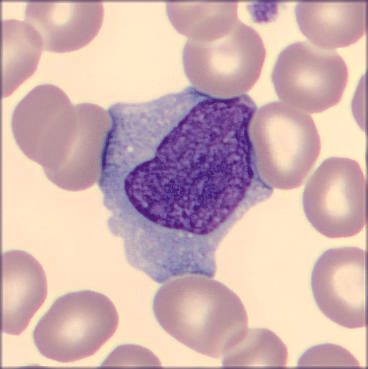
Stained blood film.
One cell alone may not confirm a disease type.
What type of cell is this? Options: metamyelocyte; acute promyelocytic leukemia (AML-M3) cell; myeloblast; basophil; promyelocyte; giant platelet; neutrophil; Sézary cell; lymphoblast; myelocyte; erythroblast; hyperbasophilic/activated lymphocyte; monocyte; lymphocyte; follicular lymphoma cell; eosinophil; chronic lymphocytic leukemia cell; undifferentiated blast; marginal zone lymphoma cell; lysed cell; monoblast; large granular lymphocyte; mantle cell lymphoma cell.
This is a hyperbasophilic/activated lymphocyte.